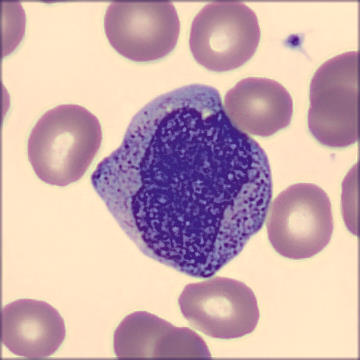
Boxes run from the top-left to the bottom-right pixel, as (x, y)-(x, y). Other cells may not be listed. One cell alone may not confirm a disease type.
Peripheral blood smear.
Acute promyelocytic leukemia (AML-M3) cell: (93, 82)-(274, 280)